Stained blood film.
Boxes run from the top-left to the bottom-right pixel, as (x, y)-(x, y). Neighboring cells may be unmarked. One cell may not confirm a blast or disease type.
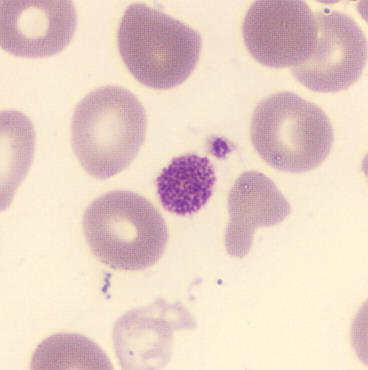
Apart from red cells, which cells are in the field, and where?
Giant platelet: (137, 147)-(219, 212)